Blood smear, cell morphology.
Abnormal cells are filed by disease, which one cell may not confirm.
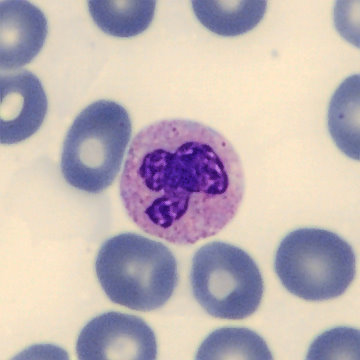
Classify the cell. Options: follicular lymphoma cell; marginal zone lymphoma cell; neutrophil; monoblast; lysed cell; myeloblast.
The cell is a neutrophil.